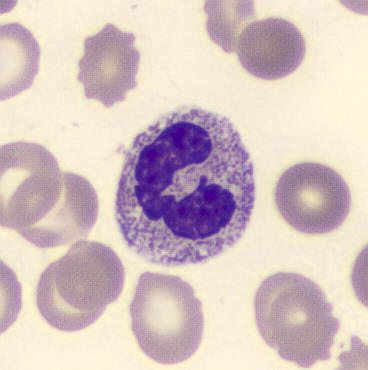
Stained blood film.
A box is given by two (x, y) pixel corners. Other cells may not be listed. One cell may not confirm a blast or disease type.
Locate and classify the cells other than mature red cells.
Neutrophil: (113, 104)-(259, 269)